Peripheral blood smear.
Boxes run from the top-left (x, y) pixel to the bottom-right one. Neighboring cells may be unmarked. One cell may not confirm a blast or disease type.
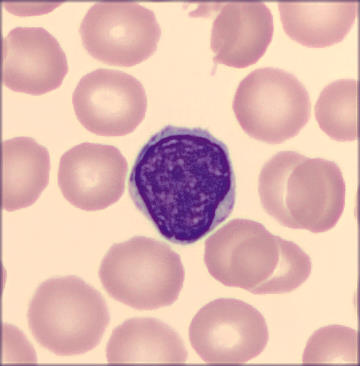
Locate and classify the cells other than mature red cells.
Lymphocyte: (128, 122) to (236, 245)